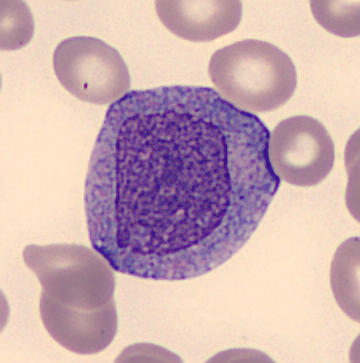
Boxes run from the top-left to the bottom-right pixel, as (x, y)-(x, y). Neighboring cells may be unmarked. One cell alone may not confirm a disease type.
Stained blood film.
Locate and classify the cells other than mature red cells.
Monoblast: (80, 77)-(276, 279)